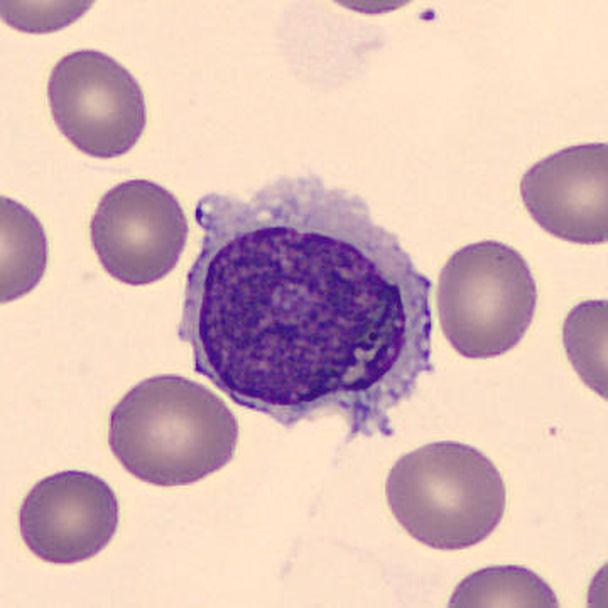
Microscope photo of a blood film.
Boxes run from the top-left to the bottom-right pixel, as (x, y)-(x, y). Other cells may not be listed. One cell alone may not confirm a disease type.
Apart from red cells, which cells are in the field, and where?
Marginal zone lymphoma cell: (180, 177)-(435, 436)